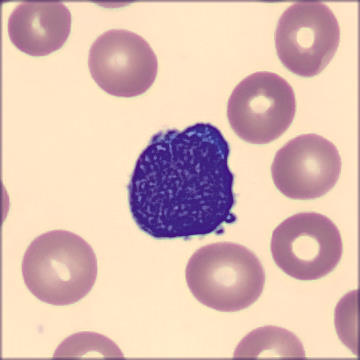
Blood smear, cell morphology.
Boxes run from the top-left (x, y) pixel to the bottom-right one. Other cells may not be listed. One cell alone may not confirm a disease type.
Acute promyelocytic leukemia (AML-M3) cell: (125, 121) to (238, 242)